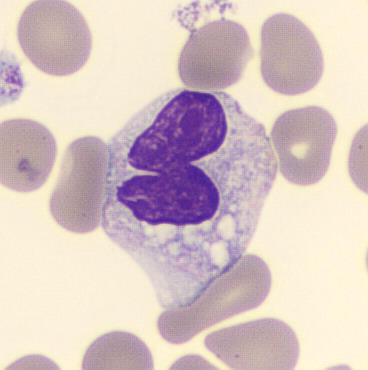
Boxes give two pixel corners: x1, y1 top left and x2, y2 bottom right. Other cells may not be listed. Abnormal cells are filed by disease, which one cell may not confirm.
Stained blood film.
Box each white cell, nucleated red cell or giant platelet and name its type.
Monocyte: x1=100 y1=84 x2=276 y2=307